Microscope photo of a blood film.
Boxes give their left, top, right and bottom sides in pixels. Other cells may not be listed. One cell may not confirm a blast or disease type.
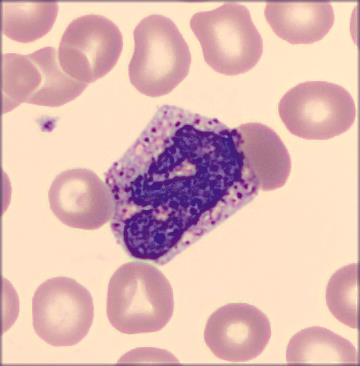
left=102, top=104, right=256, bottom=266: basophil